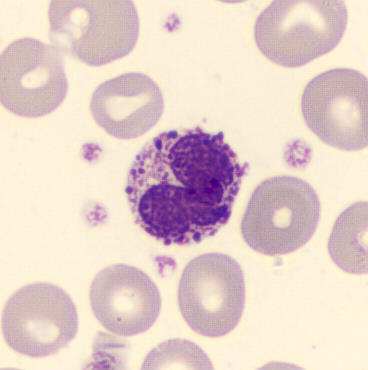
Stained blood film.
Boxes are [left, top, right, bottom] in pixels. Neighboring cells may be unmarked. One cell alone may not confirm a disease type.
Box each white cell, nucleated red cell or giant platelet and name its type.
Basophil: [125, 126, 245, 248]